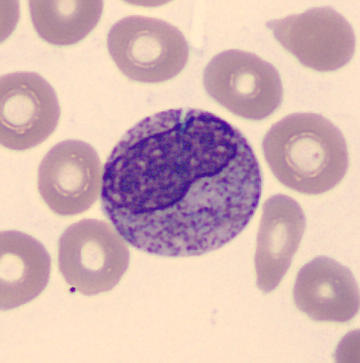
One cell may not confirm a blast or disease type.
Microscope photo of a blood film.
Classified as a metamyelocyte.